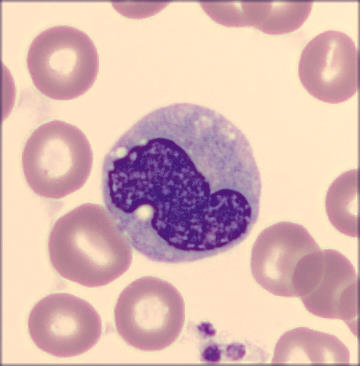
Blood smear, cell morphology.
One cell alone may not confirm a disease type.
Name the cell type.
The cell is a monocyte.